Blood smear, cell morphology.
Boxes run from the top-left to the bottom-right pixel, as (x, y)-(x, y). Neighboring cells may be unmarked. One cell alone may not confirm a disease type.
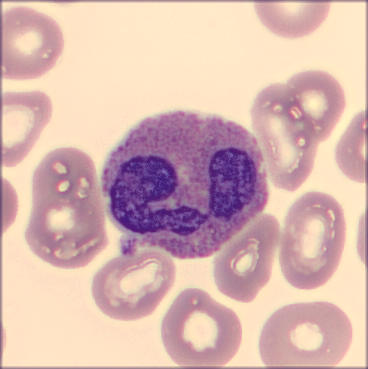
Eosinophil: (100, 106)-(269, 259)